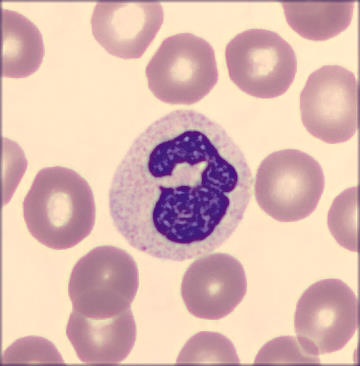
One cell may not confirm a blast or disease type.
Peripheral blood smear.
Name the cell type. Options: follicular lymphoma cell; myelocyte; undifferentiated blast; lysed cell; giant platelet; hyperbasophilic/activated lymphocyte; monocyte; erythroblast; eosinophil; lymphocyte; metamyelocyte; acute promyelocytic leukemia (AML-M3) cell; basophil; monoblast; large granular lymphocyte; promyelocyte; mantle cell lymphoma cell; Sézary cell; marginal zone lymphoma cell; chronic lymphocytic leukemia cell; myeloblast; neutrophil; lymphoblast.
Neutrophil.